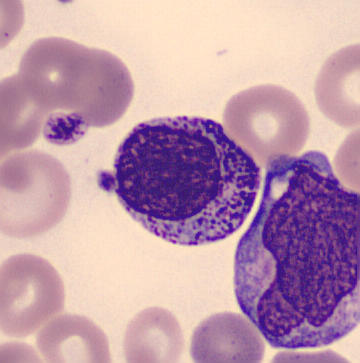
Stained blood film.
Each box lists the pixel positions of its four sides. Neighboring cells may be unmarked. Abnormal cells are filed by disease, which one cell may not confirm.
Myelocyte: left=110, top=113, right=261, bottom=247
Monocyte: left=211, top=149, right=353, bottom=350